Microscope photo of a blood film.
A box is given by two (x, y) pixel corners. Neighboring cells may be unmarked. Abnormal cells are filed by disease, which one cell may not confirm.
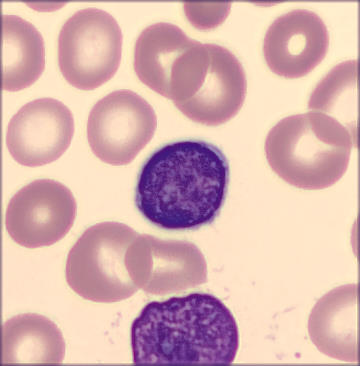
(125, 268)-(229, 366): chronic lymphocytic leukemia cell
(132, 135)-(231, 231): chronic lymphocytic leukemia cell